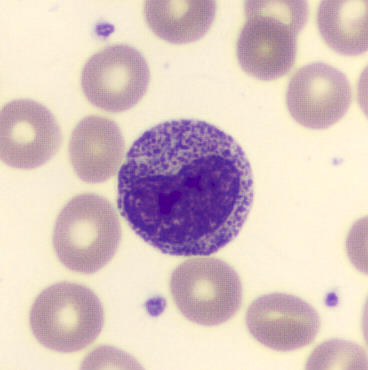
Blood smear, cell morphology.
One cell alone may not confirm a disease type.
Classified as a metamyelocyte.